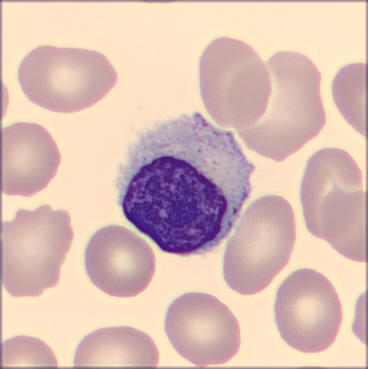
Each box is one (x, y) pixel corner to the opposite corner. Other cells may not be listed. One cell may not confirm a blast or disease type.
Blood smear, cell morphology.
(115, 111) to (253, 260): large granular lymphocyte